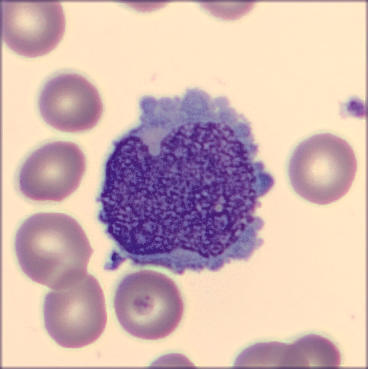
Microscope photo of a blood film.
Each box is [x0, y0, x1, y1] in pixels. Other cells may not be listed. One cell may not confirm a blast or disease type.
[94, 87, 270, 278]: lymphoblast